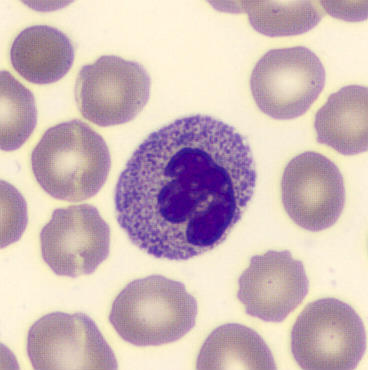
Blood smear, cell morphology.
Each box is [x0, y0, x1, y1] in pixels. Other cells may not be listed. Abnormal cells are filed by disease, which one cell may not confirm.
[112, 111, 259, 263]: neutrophil